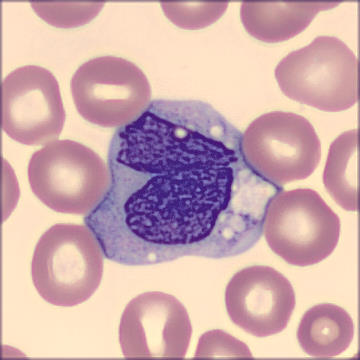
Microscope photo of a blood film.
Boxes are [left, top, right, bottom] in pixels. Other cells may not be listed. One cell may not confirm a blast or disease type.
[84, 96, 268, 268]: monocyte